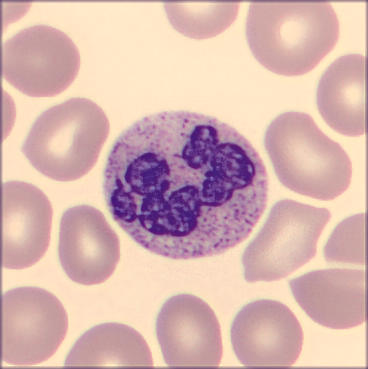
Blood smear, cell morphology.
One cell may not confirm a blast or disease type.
Neutrophil.